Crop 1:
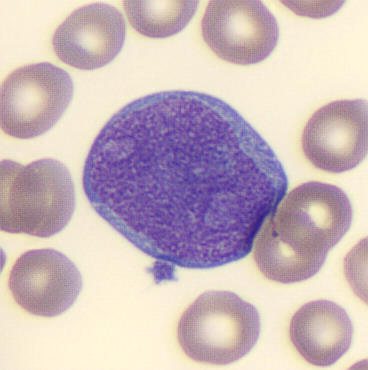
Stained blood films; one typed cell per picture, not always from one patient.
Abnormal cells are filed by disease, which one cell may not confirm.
Myeloblast.
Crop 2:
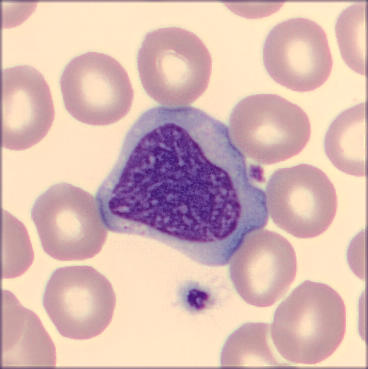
Hyperbasophilic/activated lymphocyte.
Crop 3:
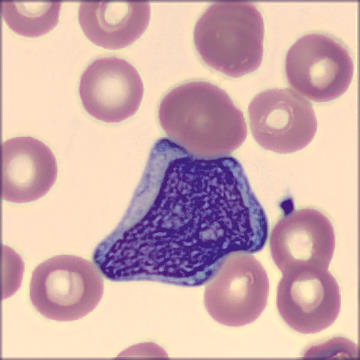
Undifferentiated blast.
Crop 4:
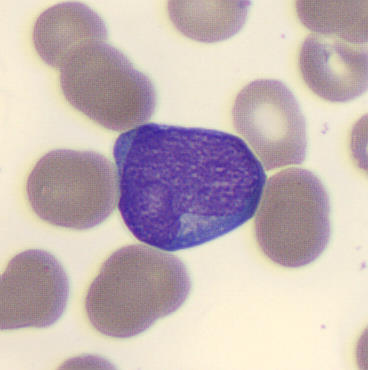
Myeloblast.
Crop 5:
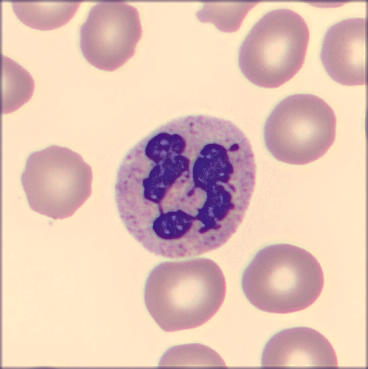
Neutrophil.
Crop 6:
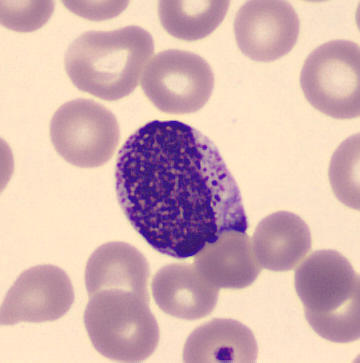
Myelocyte.